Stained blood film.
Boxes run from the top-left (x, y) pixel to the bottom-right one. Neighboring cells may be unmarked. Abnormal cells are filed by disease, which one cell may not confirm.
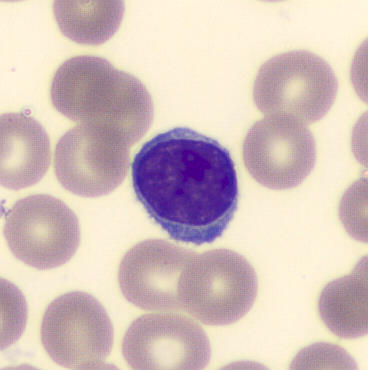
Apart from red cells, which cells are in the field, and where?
Lymphocyte: (130, 123) to (241, 246)